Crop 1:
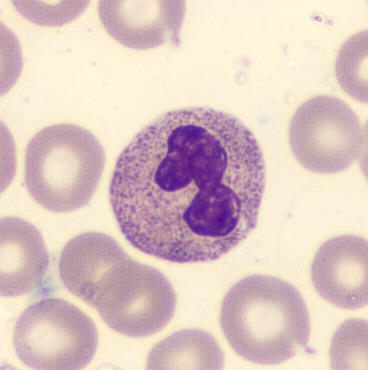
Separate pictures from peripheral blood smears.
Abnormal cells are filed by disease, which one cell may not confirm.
Neutrophil.
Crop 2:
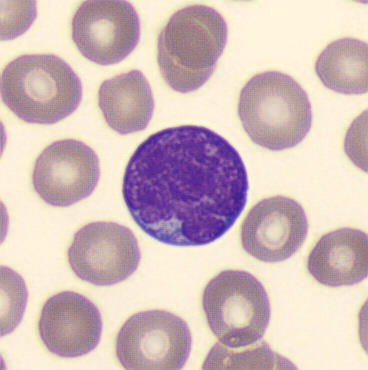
Lymphoblast.
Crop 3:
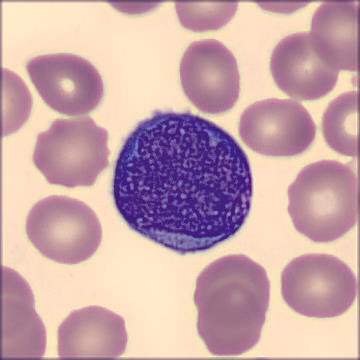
Acute promyelocytic leukemia (AML-M3) cell.
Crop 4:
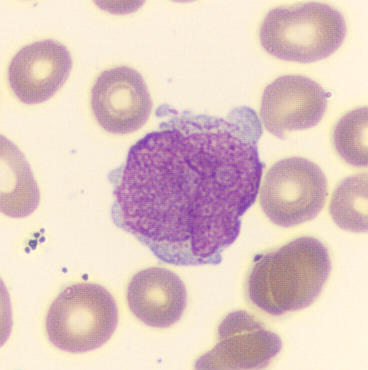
Acute promyelocytic leukemia (AML-M3) cell.